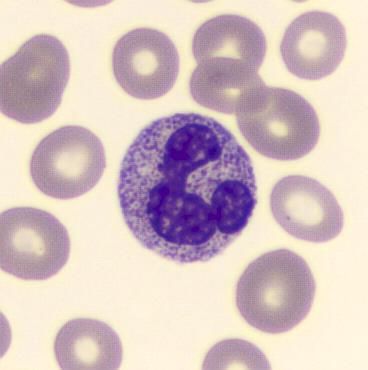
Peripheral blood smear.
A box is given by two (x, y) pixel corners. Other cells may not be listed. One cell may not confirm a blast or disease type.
Neutrophil: (114, 109)-(260, 267)